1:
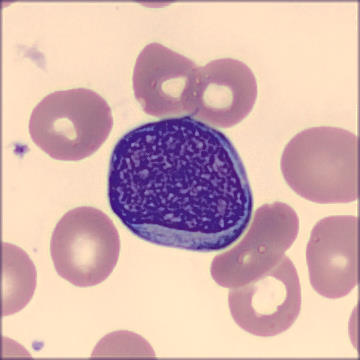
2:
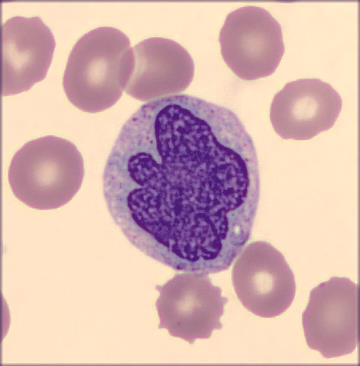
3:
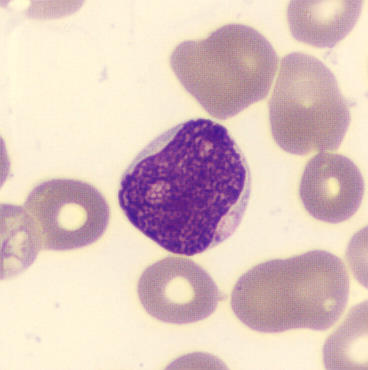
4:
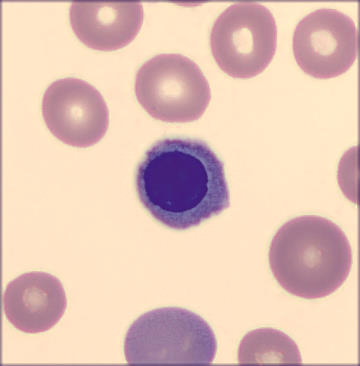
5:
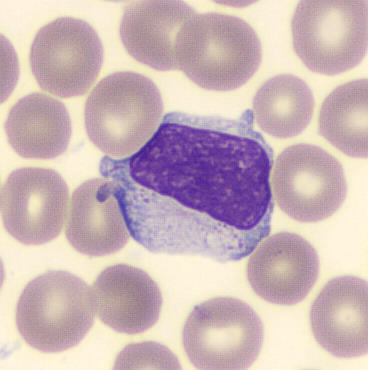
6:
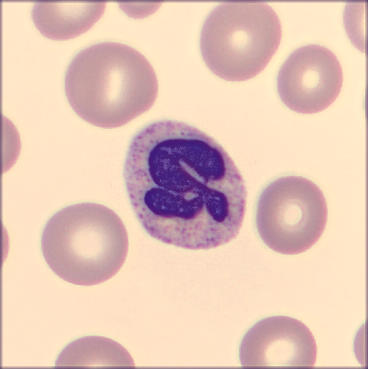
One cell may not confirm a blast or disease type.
Cells from blood smears; they may come from different patients.
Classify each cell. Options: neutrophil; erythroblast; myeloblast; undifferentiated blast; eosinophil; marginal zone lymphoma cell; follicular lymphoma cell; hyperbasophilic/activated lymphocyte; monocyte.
1: undifferentiated blast
2: monocyte
3: myeloblast
4: erythroblast
5: hyperbasophilic/activated lymphocyte
6: neutrophil